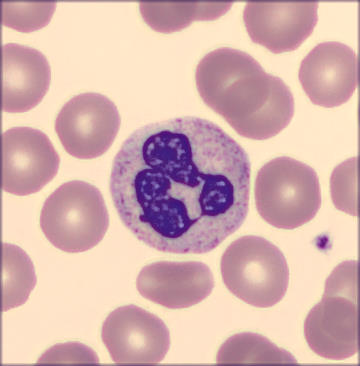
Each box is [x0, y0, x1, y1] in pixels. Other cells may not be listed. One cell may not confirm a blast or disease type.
Blood smear, cell morphology.
[108, 115, 252, 258]: neutrophil